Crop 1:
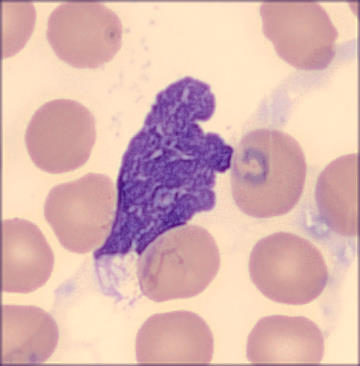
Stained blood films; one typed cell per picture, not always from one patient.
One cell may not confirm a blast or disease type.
Lysed cell.
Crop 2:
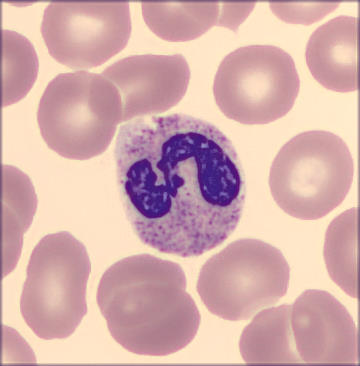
Neutrophil.